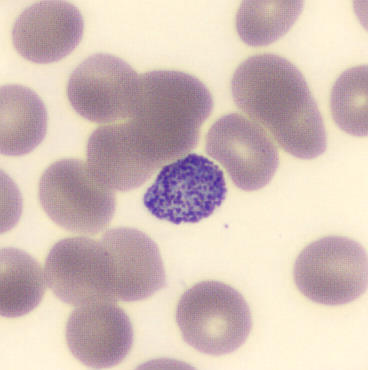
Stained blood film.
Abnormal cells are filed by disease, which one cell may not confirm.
The cell is a giant platelet.